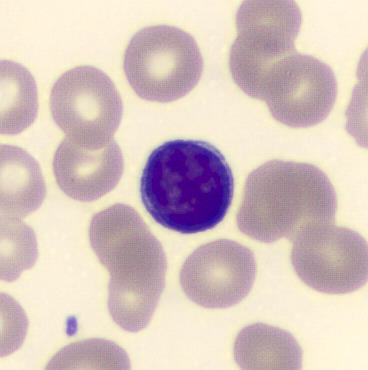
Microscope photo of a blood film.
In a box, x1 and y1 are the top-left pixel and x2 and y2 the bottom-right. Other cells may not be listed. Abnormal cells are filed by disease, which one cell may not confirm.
x1=138 y1=134 x2=236 y2=235: chronic lymphocytic leukemia cell